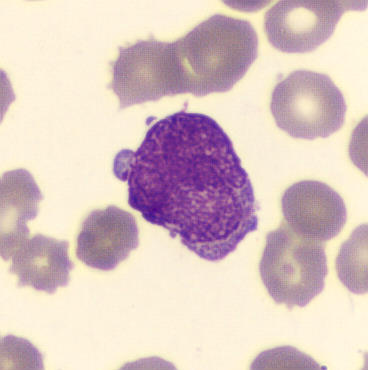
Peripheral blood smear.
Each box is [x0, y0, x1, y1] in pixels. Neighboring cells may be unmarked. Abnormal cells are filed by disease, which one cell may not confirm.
[117, 107, 260, 262]: acute promyelocytic leukemia (AML-M3) cell